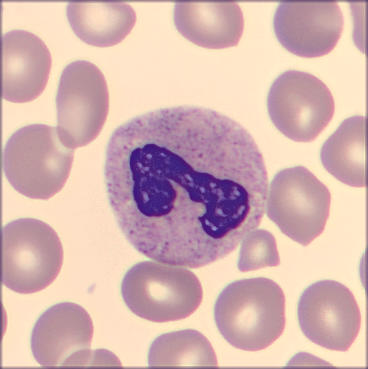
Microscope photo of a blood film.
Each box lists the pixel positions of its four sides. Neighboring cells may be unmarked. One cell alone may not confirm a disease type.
Neutrophil: left=102, top=105, right=268, bottom=269